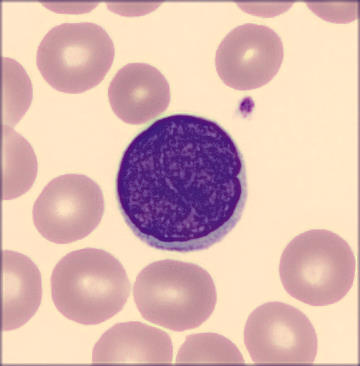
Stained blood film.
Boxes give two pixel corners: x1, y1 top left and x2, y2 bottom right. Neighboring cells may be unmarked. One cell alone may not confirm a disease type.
x1=113 y1=113 x2=249 y2=255: Sézary cell